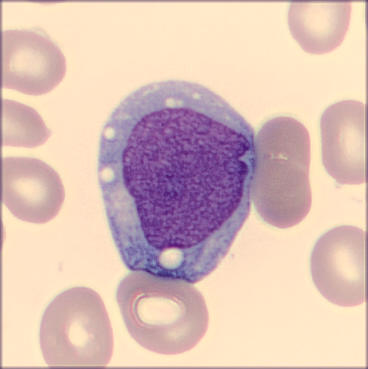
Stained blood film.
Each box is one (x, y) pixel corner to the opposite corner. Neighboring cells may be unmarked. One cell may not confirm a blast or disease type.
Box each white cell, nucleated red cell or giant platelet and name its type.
Monoblast: (95, 77) to (257, 287)